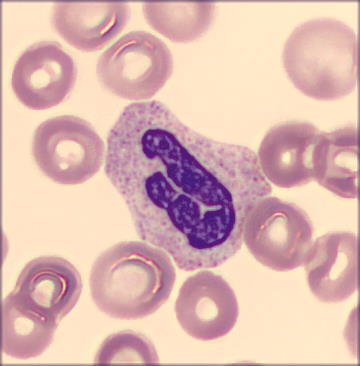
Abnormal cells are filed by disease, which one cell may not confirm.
Stained blood film.
Cell type: neutrophil.